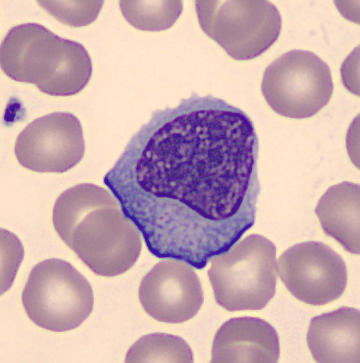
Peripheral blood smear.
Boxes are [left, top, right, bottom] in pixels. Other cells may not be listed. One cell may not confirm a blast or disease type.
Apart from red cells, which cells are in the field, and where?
Hyperbasophilic/activated lymphocyte: [104, 93, 262, 270]